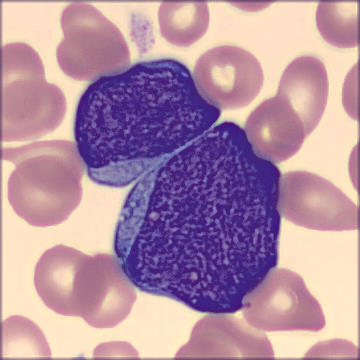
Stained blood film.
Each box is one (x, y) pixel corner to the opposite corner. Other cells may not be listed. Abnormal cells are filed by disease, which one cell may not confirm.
Undifferentiated blast: (71, 56) to (217, 189)
Undifferentiated blast: (114, 122) to (283, 313)